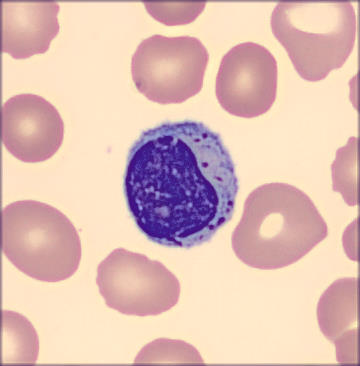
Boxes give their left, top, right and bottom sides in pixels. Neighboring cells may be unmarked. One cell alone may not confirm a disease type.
Microscope photo of a blood film.
Large granular lymphocyte: left=121, top=118, right=239, bottom=250